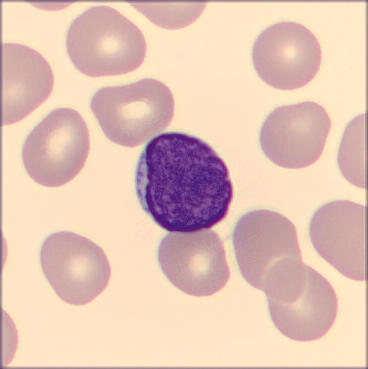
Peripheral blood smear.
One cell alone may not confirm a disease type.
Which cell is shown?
Chronic lymphocytic leukemia cell.